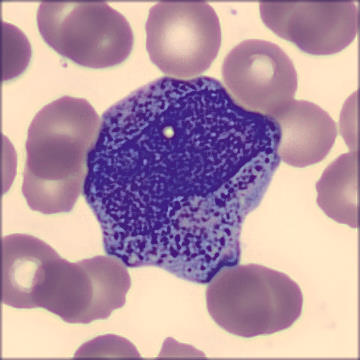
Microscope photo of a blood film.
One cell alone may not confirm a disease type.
The cell is an acute promyelocytic leukemia (AML-M3) cell.